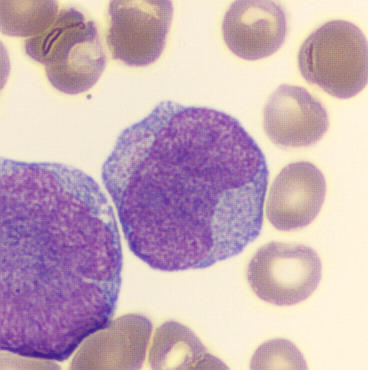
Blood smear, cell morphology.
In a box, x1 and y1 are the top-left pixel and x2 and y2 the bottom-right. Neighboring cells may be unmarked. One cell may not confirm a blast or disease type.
Acute promyelocytic leukemia (AML-M3) cell: x1=0 y1=149 x2=120 y2=368
Acute promyelocytic leukemia (AML-M3) cell: x1=98 y1=98 x2=274 y2=277